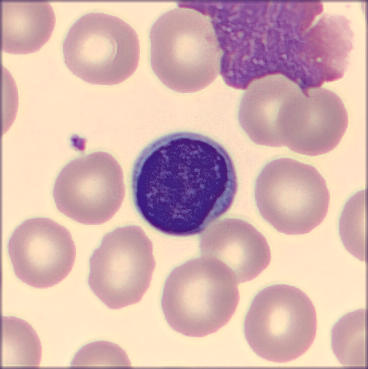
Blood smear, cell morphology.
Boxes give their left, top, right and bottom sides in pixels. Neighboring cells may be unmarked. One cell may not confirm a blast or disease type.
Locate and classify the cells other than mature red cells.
Chronic lymphocytic leukemia cell: left=129, top=127, right=239, bottom=237
Lysed cell: left=178, top=5, right=350, bottom=97